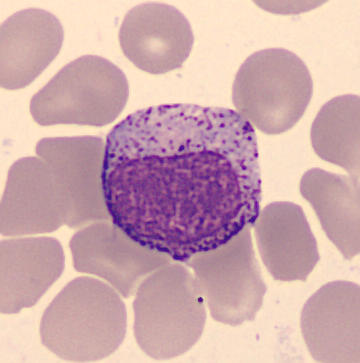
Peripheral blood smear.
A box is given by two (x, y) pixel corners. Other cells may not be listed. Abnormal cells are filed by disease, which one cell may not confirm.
(99, 101)-(261, 262): myelocyte